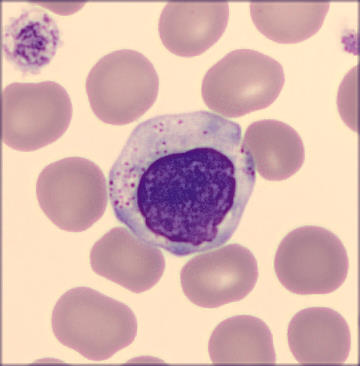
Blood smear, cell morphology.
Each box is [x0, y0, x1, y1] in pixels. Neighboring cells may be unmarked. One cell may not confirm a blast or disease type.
[1, 5, 61, 73]: giant platelet
[108, 107, 255, 257]: large granular lymphocyte